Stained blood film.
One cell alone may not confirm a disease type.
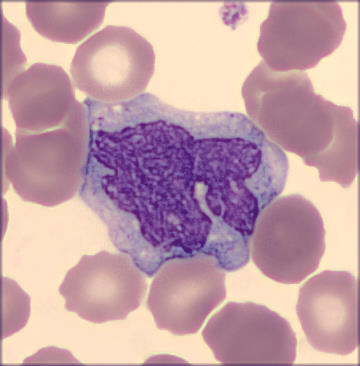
Classified as a monocyte.